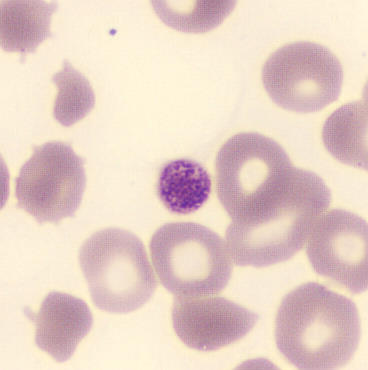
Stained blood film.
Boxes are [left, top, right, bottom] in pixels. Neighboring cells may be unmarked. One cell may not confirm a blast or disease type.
[141, 145, 223, 222]: giant platelet